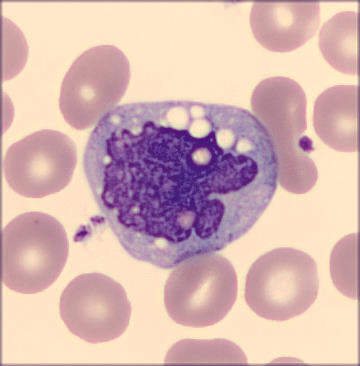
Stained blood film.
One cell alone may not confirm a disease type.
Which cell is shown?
Monocyte.